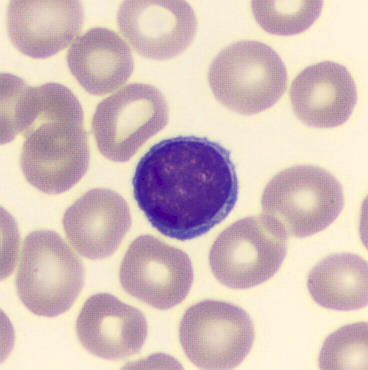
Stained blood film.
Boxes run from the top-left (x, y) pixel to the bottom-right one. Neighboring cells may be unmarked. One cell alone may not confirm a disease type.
(130, 132) to (241, 241): marginal zone lymphoma cell